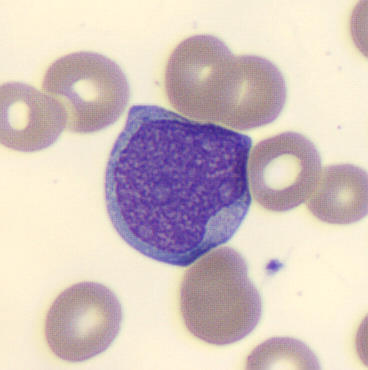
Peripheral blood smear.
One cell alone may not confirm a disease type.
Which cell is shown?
The cell is a myeloblast.